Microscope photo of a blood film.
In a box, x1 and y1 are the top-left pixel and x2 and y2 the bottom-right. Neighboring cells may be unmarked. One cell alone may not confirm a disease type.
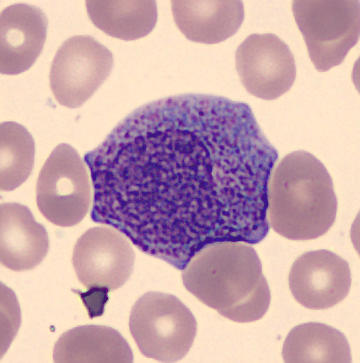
Promyelocyte: x1=83 y1=88 x2=280 y2=271